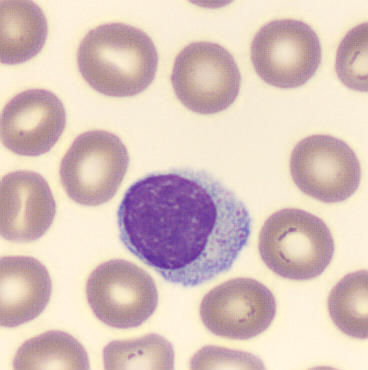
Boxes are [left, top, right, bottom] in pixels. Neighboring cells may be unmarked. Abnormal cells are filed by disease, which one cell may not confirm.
Microscope photo of a blood film.
Large granular lymphocyte: [114, 163, 252, 288]